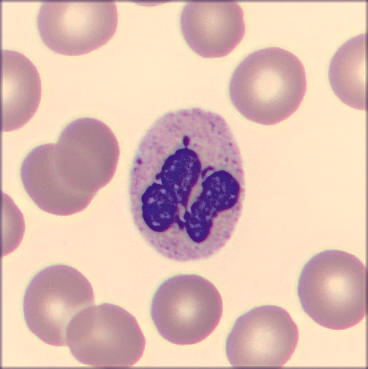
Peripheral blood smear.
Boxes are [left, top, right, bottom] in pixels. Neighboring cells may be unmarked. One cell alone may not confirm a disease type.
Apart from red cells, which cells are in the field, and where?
Neutrophil: [127, 107, 246, 262]